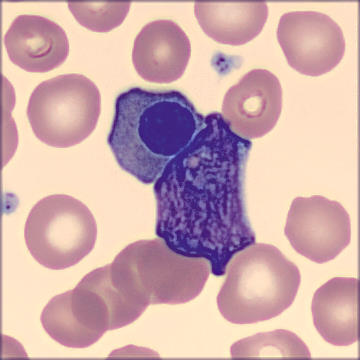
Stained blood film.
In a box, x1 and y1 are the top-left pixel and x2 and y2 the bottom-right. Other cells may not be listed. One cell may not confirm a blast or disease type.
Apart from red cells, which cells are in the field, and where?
Erythroblast: x1=97 y1=69 x2=189 y2=168
Lymphoblast: x1=153 y1=111 x2=254 y2=275